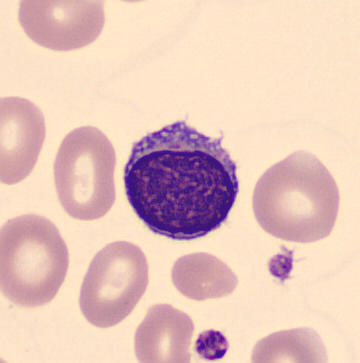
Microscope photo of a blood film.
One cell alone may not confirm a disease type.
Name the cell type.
Marginal zone lymphoma cell.